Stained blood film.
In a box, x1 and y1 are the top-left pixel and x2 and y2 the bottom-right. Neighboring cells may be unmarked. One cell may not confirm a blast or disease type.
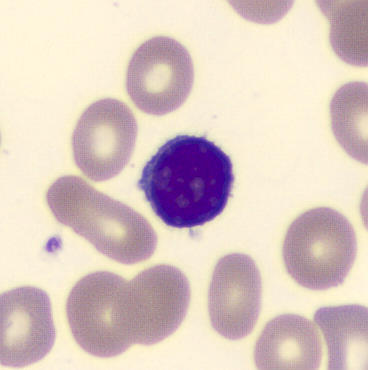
Lymphocyte: x1=138 y1=131 x2=237 y2=230